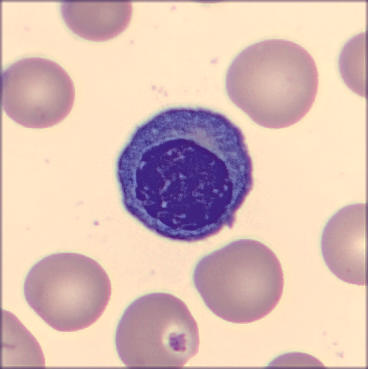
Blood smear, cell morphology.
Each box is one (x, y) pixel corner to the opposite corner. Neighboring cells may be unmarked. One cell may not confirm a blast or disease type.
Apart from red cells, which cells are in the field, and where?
Erythroblast: (112, 104) to (253, 244)